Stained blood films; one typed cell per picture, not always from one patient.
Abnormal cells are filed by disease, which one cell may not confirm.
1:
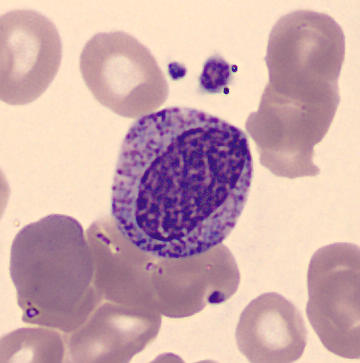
Myelocyte.
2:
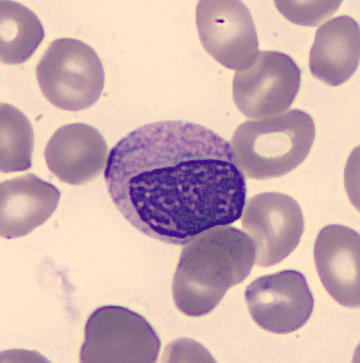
Myelocyte.
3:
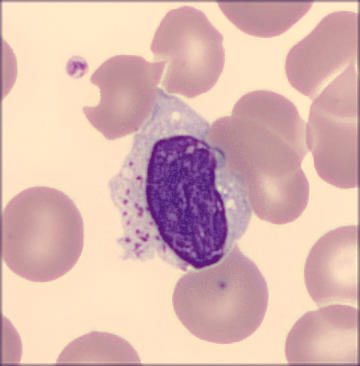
Large granular lymphocyte.
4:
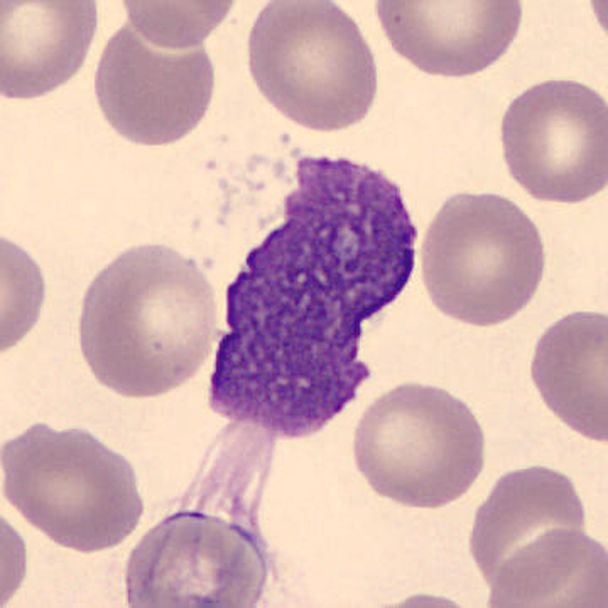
Lysed cell.